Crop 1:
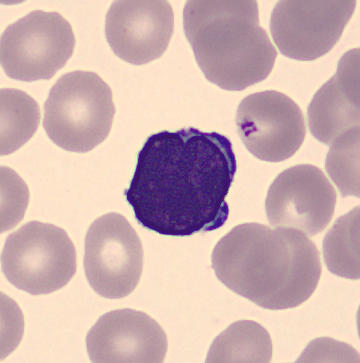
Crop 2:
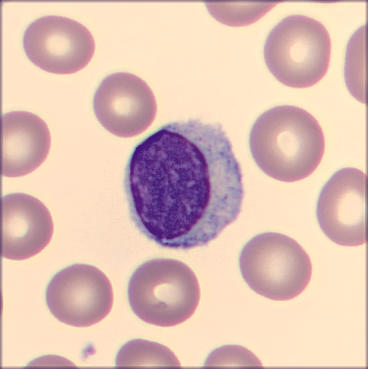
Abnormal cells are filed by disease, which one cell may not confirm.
Cells from blood smears; they may come from different patients.
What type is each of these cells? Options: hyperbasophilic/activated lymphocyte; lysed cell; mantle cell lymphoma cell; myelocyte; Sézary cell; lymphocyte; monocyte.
Crop 1: Sézary cell
Crop 2: lymphocyte